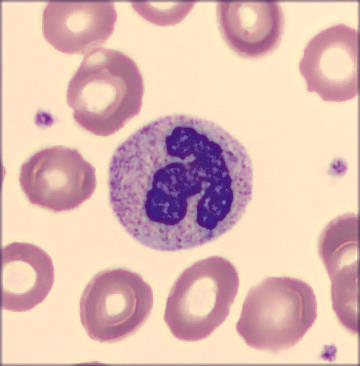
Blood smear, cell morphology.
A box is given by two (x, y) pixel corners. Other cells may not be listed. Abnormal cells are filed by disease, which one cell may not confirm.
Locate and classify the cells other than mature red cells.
Neutrophil: (104, 112)-(252, 255)